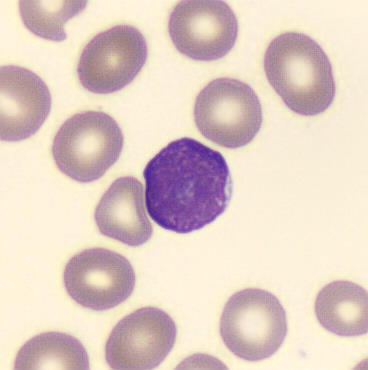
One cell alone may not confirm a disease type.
Stained blood film.
Undifferentiated blast.